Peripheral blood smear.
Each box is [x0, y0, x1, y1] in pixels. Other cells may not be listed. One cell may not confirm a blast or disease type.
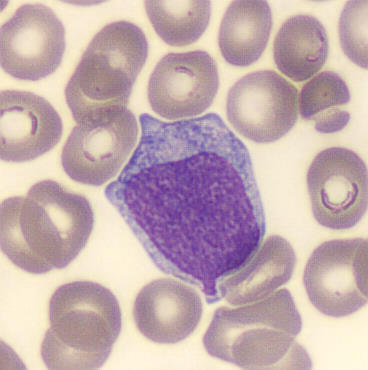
Undifferentiated blast: [104, 105, 269, 297]